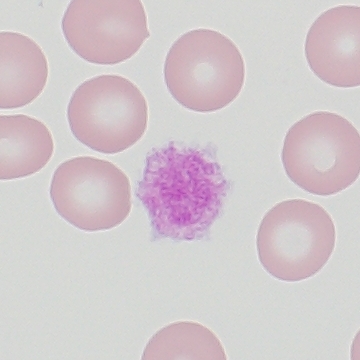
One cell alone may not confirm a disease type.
Peripheral blood smear.
Giant platelet.